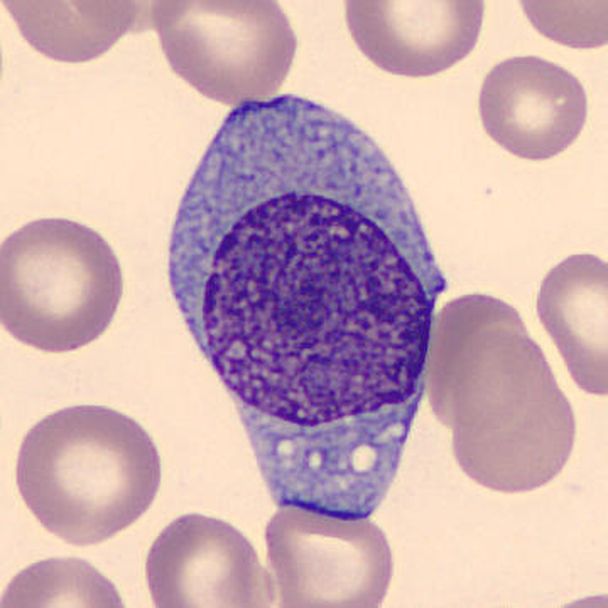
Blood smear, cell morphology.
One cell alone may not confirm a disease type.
Cell type: monoblast.